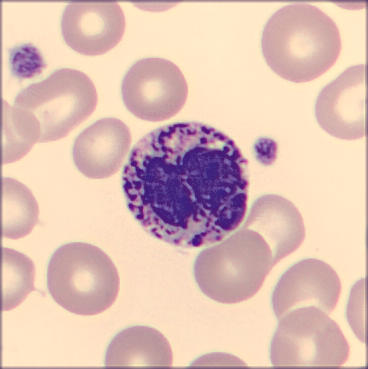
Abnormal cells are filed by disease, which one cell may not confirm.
Blood smear, cell morphology.
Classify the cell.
Basophil.